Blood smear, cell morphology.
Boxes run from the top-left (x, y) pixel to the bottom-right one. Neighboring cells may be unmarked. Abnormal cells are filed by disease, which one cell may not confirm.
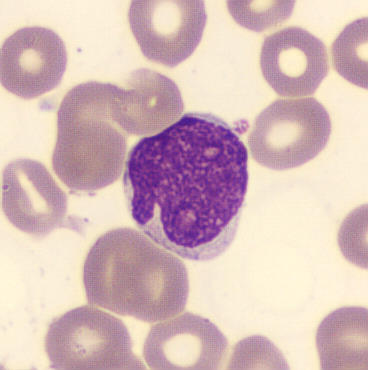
(124, 109) to (253, 263): myeloblast